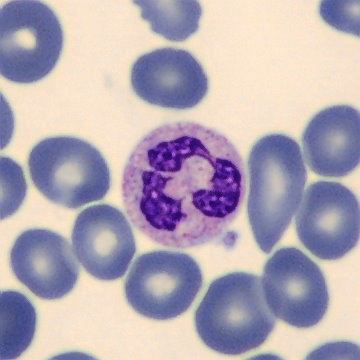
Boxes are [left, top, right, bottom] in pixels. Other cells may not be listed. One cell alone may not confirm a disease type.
Peripheral blood smear.
Neutrophil: [120, 118, 248, 252]